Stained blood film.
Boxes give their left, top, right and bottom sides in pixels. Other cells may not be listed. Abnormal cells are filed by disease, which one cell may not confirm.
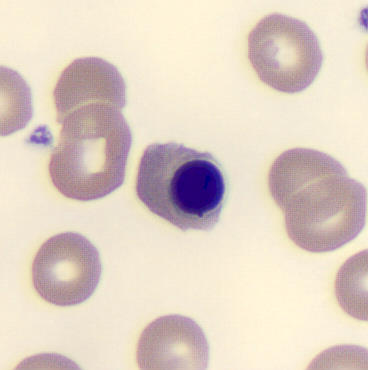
Erythroblast: left=134, top=139, right=229, bottom=232